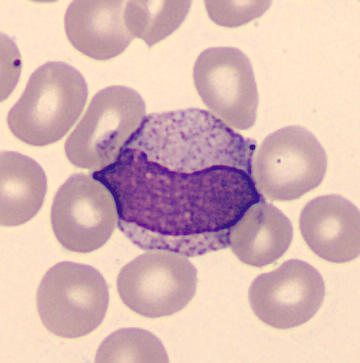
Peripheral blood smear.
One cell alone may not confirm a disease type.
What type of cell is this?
The cell is a metamyelocyte.